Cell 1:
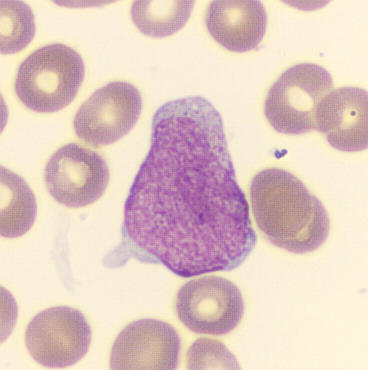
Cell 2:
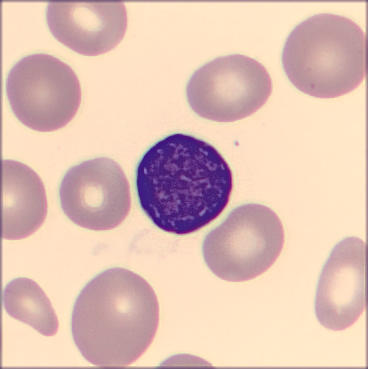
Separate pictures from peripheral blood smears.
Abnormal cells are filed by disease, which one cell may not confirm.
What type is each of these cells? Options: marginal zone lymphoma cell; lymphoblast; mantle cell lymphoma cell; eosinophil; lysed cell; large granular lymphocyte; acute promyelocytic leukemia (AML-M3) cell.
Cell 1: acute promyelocytic leukemia (AML-M3) cell
Cell 2: lymphoblast